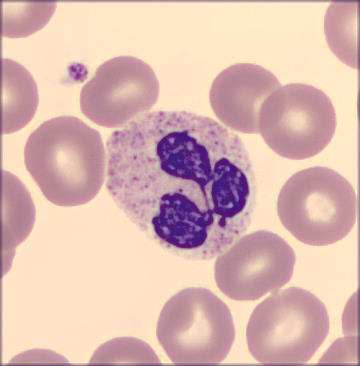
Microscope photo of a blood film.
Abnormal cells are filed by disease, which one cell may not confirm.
The cell is a neutrophil.